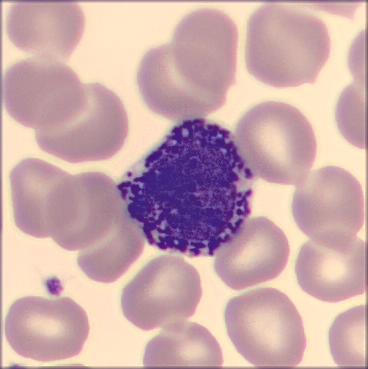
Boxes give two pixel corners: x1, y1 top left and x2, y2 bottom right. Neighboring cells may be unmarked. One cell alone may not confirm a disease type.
Microscope photo of a blood film.
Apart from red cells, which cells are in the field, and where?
Basophil: x1=119 y1=116 x2=256 y2=259